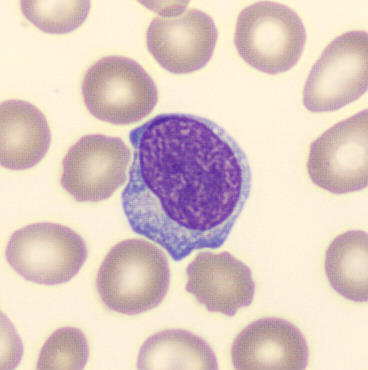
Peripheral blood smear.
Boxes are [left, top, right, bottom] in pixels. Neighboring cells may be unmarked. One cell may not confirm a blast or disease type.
Hyperbasophilic/activated lymphocyte: [120, 108, 255, 262]